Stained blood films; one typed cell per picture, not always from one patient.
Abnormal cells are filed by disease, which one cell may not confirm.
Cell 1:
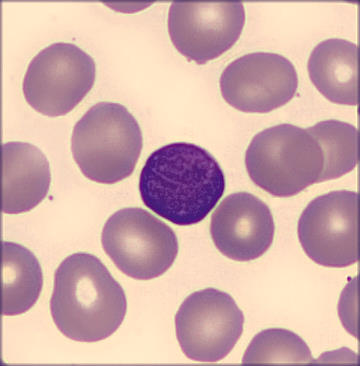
Follicular lymphoma cell.
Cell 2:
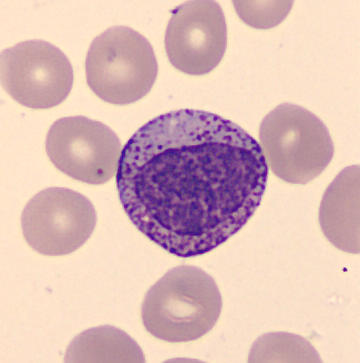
Myelocyte.
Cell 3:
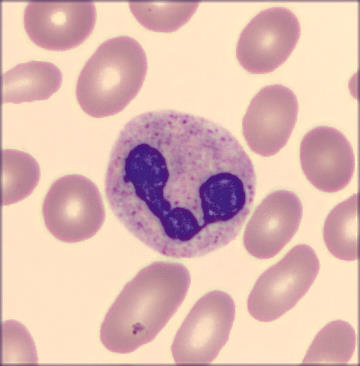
Neutrophil.
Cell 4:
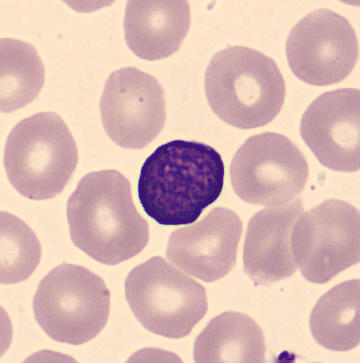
Follicular lymphoma cell.